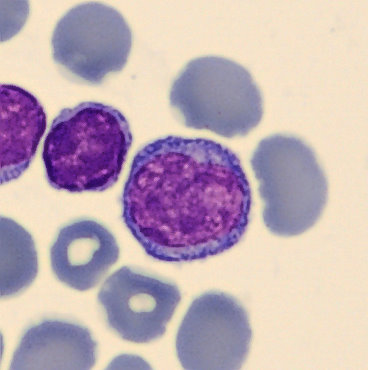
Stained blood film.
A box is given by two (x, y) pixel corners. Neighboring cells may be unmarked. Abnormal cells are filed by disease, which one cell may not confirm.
Chronic lymphocytic leukemia cell: (0, 82)-(47, 189)
Chronic lymphocytic leukemia cell: (41, 98)-(133, 194)
Chronic lymphocytic leukemia cell: (118, 133)-(256, 265)
3 cells are marked: chronic lymphocytic leukemia cell (3).